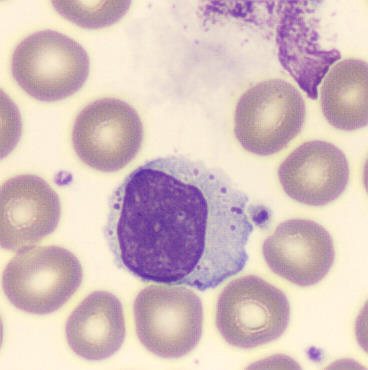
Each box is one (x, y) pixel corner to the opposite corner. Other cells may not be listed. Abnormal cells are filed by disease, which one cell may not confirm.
Microscope photo of a blood film.
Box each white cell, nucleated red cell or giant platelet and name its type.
Large granular lymphocyte: (102, 153) to (252, 293)